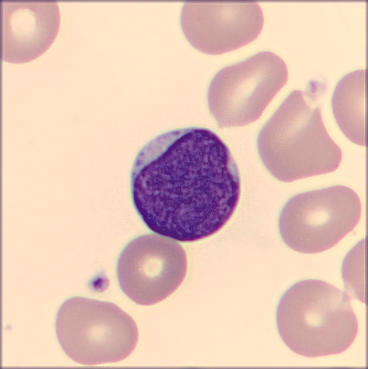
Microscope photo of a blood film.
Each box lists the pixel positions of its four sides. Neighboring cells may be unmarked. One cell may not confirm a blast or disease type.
Lymphocyte: left=127, top=125, right=239, bottom=242